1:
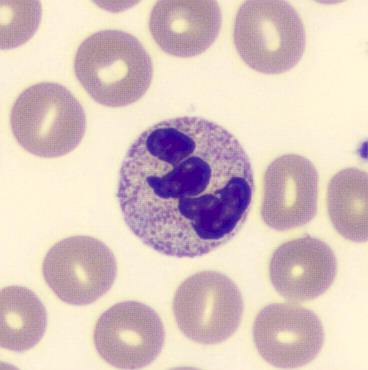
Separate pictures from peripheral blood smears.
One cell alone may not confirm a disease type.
Neutrophil.
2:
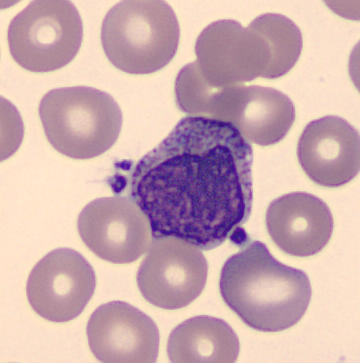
Myelocyte.
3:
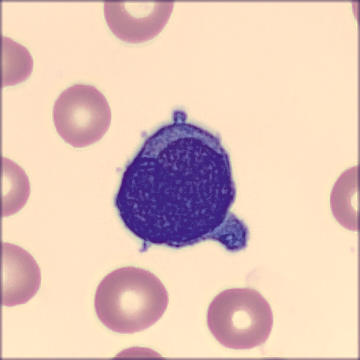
Acute promyelocytic leukemia (AML-M3) cell.
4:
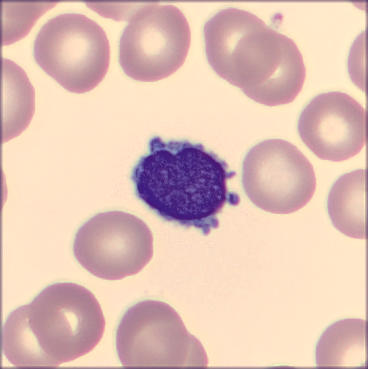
Lymphocyte.
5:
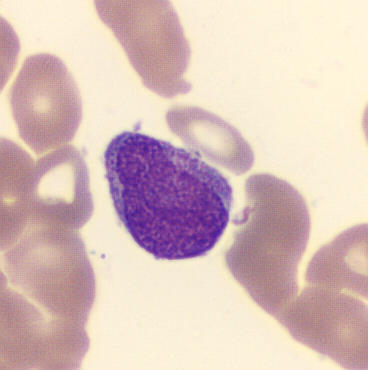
Acute promyelocytic leukemia (AML-M3) cell.
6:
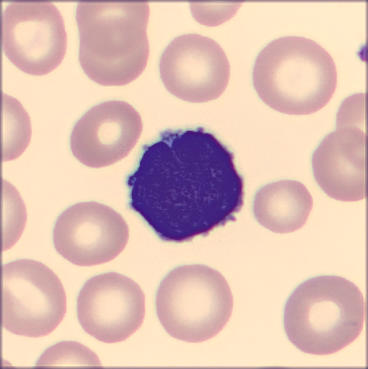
Sézary cell.
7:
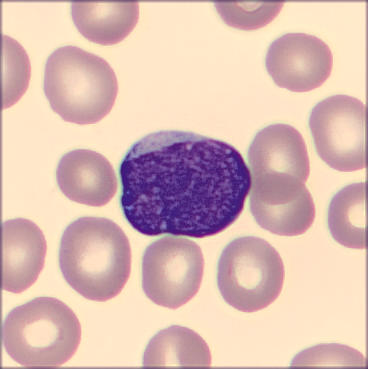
Lymphoblast.
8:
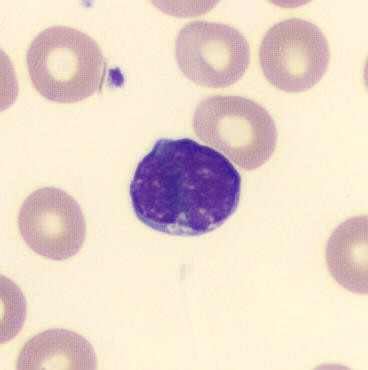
Mantle cell lymphoma cell.